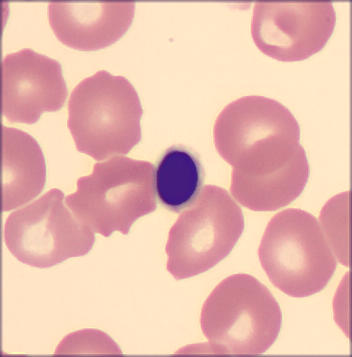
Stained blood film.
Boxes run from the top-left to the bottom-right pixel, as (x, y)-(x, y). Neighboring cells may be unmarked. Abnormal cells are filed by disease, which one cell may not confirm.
Erythroblast: (153, 146)-(205, 211)